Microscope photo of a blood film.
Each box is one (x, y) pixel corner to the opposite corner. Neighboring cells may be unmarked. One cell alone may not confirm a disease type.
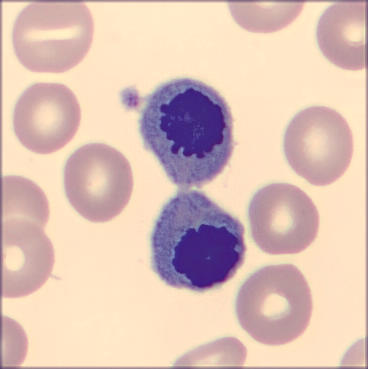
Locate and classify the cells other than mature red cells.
Erythroblast: (138, 75) to (234, 187)
Erythroblast: (148, 189) to (245, 292)